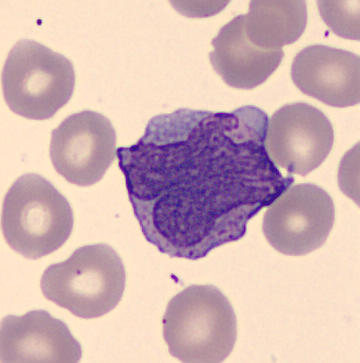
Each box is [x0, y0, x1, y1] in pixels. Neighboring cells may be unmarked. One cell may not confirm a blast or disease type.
Blood smear, cell morphology.
Acute promyelocytic leukemia (AML-M3) cell: [117, 105, 285, 261]